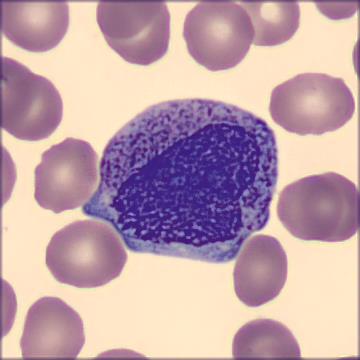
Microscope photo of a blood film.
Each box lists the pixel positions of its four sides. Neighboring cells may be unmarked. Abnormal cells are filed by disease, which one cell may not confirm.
Acute promyelocytic leukemia (AML-M3) cell: left=83, top=95, right=282, bottom=266